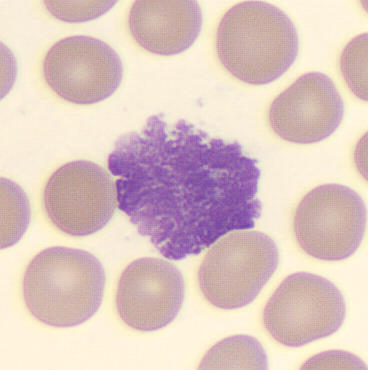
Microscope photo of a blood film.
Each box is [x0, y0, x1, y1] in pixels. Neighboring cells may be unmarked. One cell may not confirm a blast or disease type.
Lysed cell: [104, 115, 263, 261]